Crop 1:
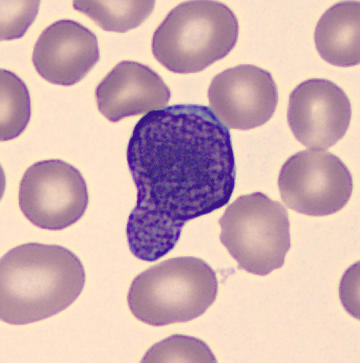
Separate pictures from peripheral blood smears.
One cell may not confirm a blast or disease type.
Acute promyelocytic leukemia (AML-M3) cell.
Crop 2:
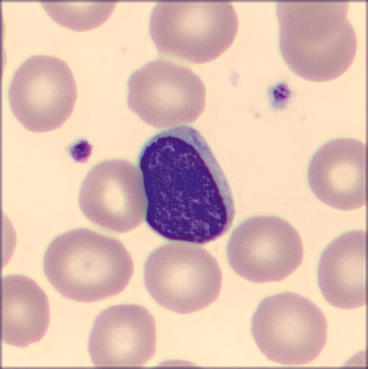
Chronic lymphocytic leukemia cell.
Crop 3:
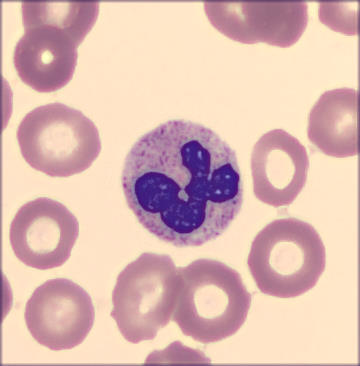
Neutrophil.